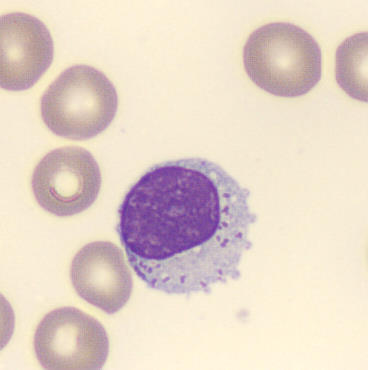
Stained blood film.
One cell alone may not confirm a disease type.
Classified as a large granular lymphocyte.